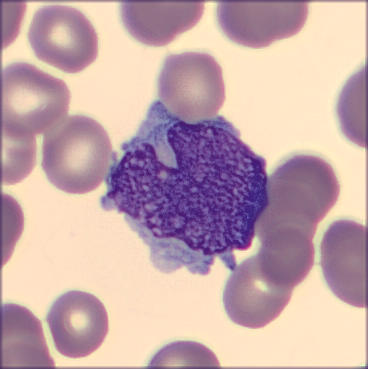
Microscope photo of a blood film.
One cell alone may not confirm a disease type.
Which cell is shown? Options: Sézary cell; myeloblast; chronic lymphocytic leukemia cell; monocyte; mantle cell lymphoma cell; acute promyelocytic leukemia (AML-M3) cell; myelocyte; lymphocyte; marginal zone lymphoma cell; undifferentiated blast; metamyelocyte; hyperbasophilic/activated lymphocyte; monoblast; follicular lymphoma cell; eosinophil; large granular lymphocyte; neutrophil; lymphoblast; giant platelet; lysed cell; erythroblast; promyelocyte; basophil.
The cell is a lymphoblast.